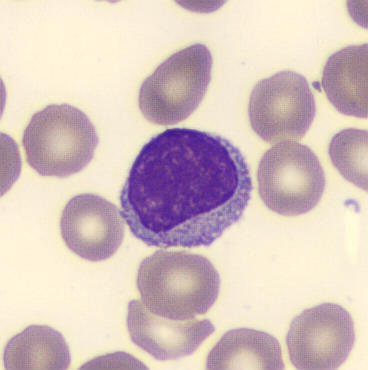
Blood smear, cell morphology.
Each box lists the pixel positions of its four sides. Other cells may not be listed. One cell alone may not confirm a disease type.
left=116, top=124, right=256, bottom=253: lymphocyte